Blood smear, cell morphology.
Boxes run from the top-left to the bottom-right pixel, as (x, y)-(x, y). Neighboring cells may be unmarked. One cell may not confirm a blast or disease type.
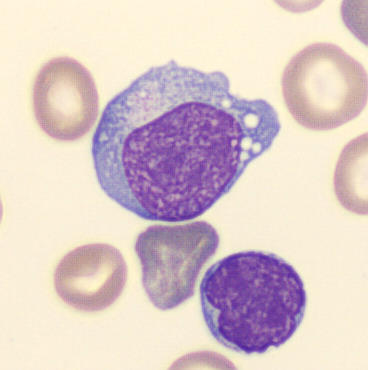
(88, 56)-(278, 229): hyperbasophilic/activated lymphocyte
(198, 247)-(309, 355): lymphocyte